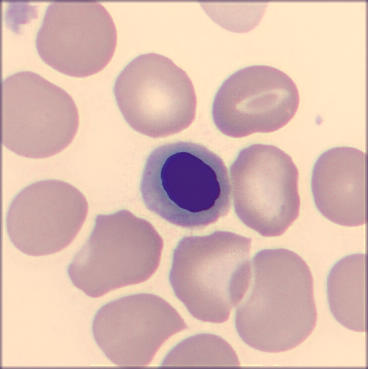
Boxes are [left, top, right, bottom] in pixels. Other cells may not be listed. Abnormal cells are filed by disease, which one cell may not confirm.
Blood smear, cell morphology.
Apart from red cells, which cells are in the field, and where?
Erythroblast: [138, 139, 233, 229]